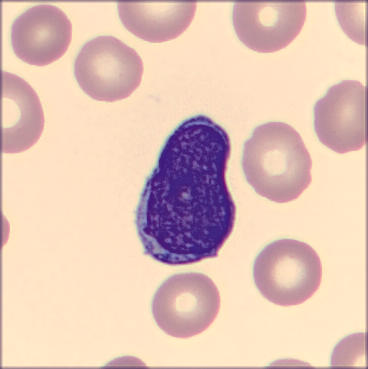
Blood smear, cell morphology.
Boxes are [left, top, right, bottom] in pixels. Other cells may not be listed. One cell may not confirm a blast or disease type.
Lymphoblast: [133, 114, 237, 267]